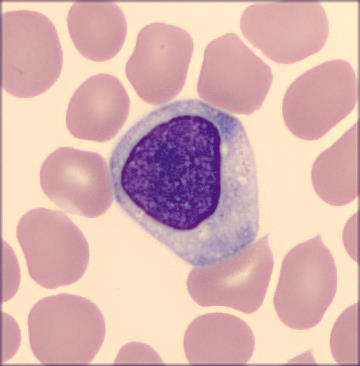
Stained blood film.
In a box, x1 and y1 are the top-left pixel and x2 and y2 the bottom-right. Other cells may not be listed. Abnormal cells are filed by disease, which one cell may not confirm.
x1=109 y1=98 x2=258 y2=267: hyperbasophilic/activated lymphocyte